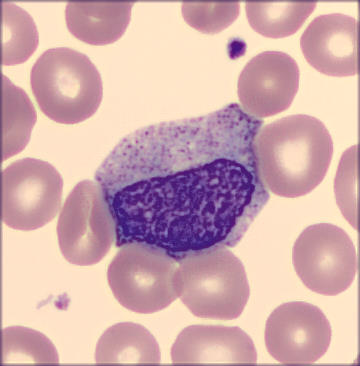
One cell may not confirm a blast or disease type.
Stained blood film.
Classified as a myelocyte.